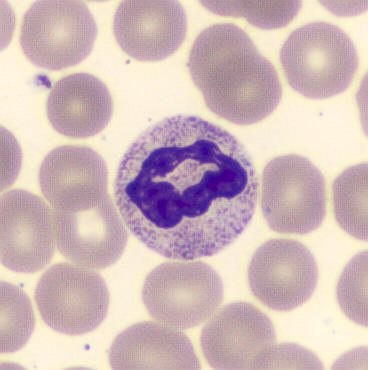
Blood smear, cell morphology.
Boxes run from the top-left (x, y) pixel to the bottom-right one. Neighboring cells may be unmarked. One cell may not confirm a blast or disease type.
Neutrophil: (112, 112) to (262, 263)